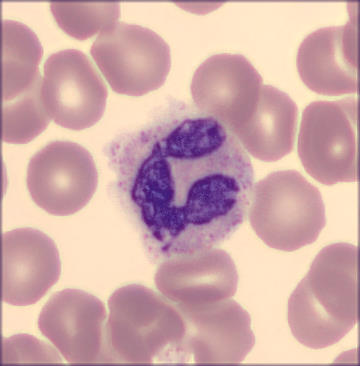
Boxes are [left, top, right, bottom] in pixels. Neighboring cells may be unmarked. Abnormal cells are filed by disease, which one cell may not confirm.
Blood smear, cell morphology.
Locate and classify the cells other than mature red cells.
Neutrophil: [115, 114, 254, 263]